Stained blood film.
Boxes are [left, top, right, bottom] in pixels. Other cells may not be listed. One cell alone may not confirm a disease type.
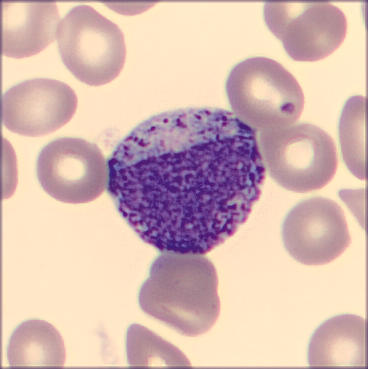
[104, 103, 267, 257]: myelocyte